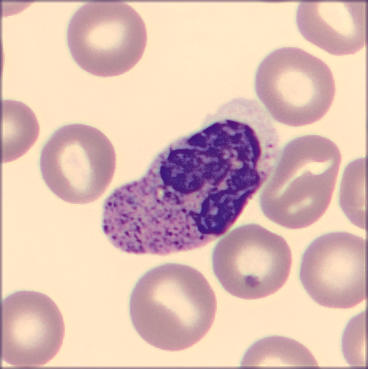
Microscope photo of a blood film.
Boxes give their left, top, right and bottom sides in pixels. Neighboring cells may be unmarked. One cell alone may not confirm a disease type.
Neutrophil: left=102, top=99, right=275, bottom=257